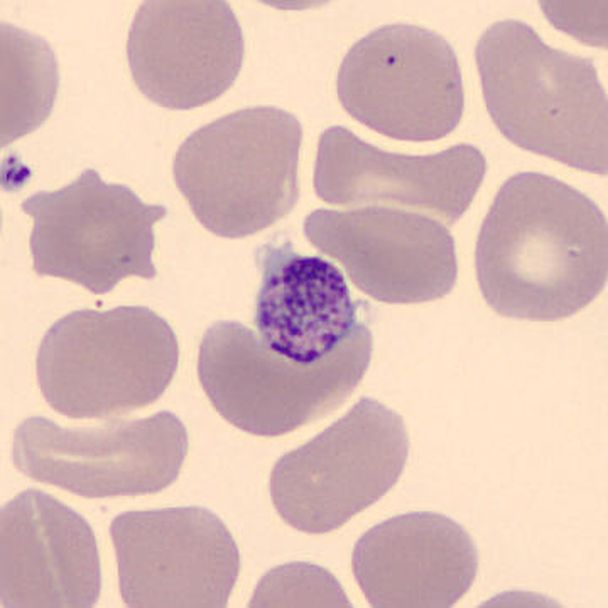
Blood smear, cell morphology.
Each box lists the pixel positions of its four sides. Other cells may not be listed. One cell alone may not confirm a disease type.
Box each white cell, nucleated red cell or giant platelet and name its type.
Giant platelet: left=205, top=219, right=375, bottom=437